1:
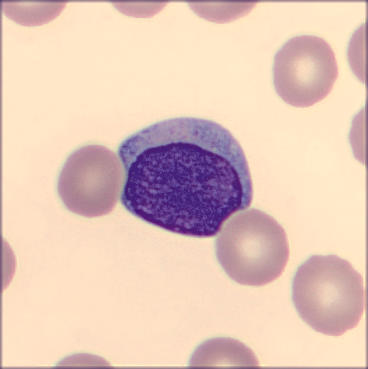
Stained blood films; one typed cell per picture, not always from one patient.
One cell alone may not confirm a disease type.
Myeloblast.
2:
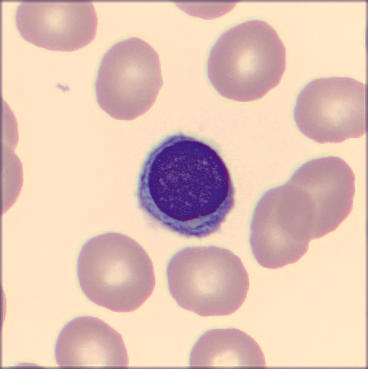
Lymphocyte.
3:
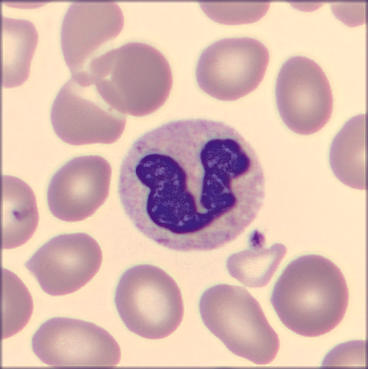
Neutrophil.
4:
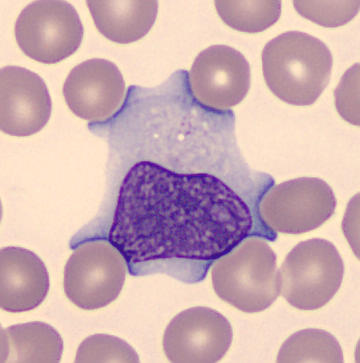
Hyperbasophilic/activated lymphocyte.